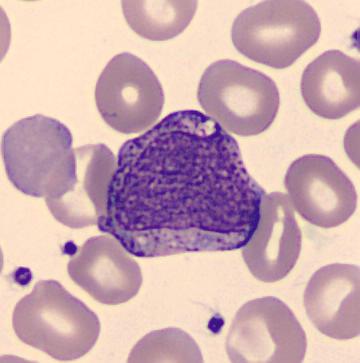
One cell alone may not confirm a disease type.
Stained blood film.
The cell is a promyelocyte.